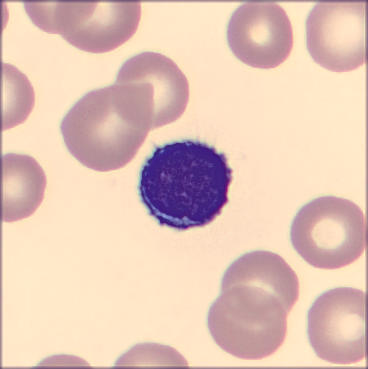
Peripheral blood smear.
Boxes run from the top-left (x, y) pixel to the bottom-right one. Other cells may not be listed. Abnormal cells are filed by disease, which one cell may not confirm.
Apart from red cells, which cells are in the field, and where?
Chronic lymphocytic leukemia cell: (135, 136) to (232, 231)